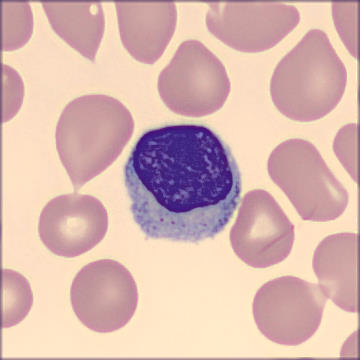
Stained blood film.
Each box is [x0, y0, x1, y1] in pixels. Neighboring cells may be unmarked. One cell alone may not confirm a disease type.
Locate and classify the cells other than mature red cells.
Large granular lymphocyte: [122, 120, 243, 245]